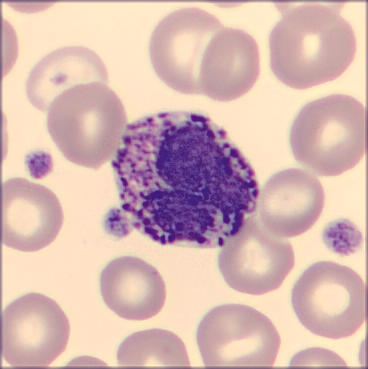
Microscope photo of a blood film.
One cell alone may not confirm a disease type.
This is a basophil.